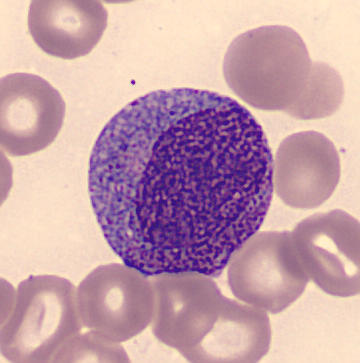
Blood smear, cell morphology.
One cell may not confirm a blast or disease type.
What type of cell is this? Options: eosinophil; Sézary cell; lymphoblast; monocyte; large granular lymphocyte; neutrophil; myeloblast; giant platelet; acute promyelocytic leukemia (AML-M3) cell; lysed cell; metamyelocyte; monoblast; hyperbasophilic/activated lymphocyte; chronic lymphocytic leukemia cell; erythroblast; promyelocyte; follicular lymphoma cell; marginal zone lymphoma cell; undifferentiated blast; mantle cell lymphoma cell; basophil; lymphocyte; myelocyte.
Promyelocyte.